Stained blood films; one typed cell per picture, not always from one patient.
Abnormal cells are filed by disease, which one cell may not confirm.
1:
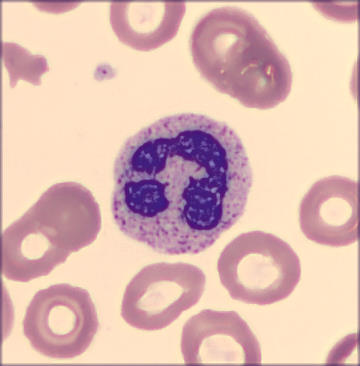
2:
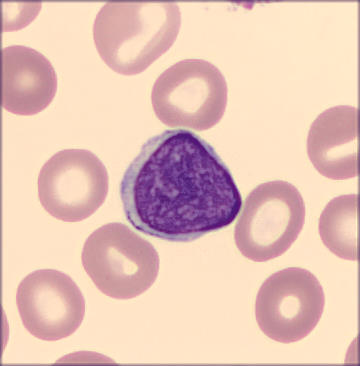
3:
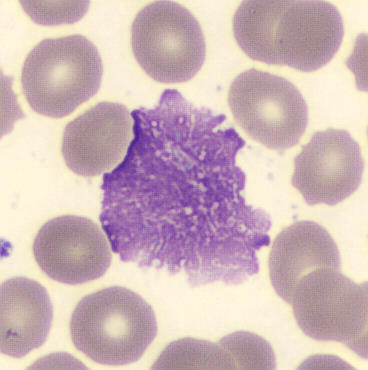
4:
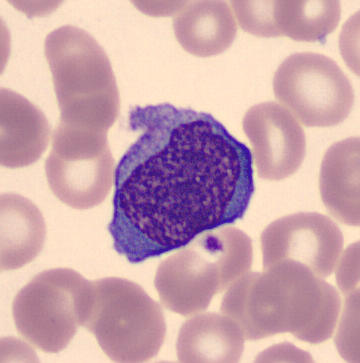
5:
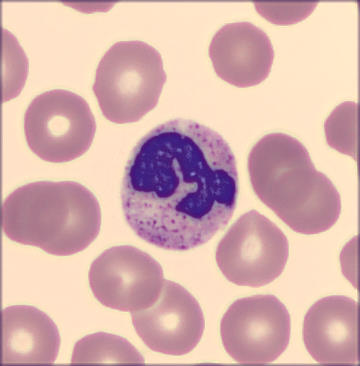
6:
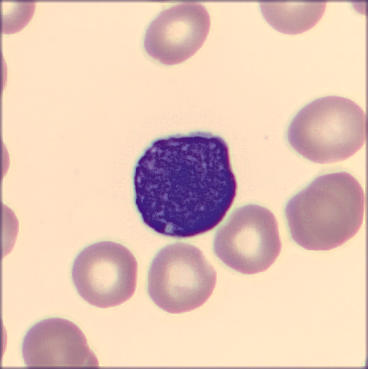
1: neutrophil
2: chronic lymphocytic leukemia cell
3: lysed cell
4: hyperbasophilic/activated lymphocyte
5: neutrophil
6: lymphoblast